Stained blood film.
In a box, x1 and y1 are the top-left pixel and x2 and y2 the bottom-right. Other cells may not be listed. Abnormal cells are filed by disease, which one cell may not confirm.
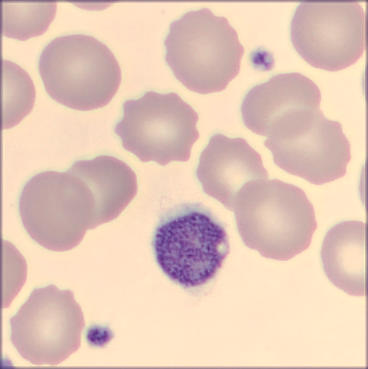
Giant platelet: x1=150 y1=204 x2=229 y2=292